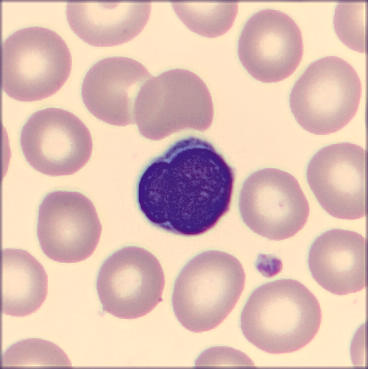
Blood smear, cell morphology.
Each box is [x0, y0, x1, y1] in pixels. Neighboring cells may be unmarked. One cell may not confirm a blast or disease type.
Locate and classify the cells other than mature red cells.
Sézary cell: [134, 134, 235, 237]